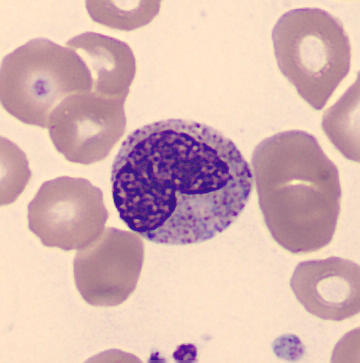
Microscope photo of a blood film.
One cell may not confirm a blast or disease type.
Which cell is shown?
This is a metamyelocyte.